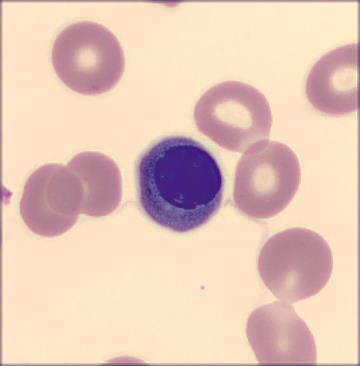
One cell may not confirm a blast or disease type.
Microscope photo of a blood film.
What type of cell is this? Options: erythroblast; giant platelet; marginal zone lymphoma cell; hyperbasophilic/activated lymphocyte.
Erythroblast.